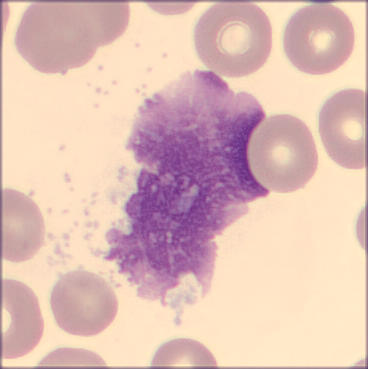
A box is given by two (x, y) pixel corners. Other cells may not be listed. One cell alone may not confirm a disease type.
Blood smear, cell morphology.
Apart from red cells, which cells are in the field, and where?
Lysed cell: (110, 68)-(268, 318)